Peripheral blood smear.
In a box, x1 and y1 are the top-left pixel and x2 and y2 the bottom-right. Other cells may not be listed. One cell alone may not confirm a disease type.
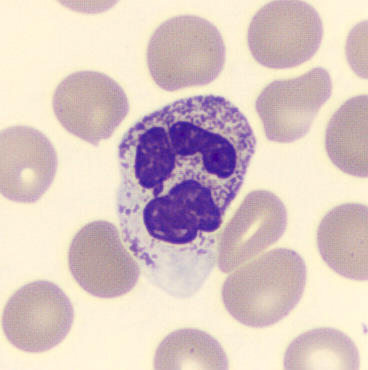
x1=115 y1=87 x2=258 y2=299: neutrophil